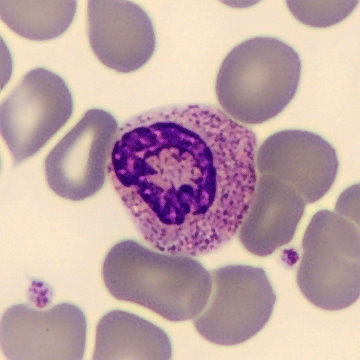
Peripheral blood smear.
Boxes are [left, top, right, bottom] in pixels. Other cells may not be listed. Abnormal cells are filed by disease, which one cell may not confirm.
[107, 100, 258, 259]: neutrophil